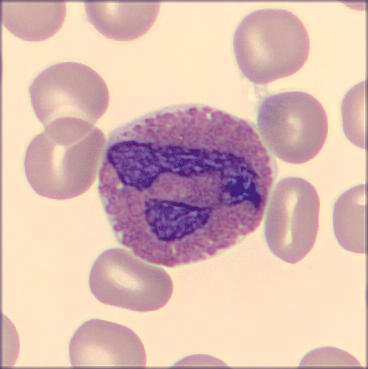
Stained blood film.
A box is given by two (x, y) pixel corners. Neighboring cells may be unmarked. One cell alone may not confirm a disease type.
Eosinophil: (96, 101)-(275, 269)